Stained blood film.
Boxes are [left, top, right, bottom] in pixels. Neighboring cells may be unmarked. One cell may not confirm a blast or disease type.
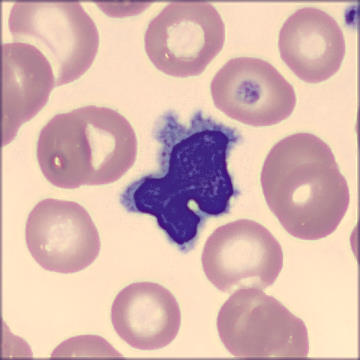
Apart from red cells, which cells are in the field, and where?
Large granular lymphocyte: [123, 108, 240, 254]